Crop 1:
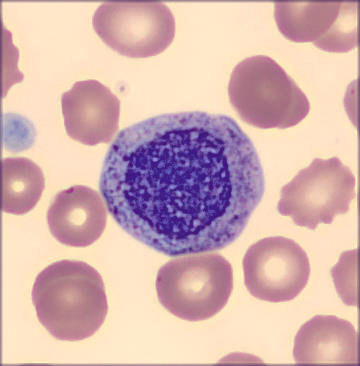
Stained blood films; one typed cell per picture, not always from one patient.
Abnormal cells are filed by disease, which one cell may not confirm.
Myelocyte.
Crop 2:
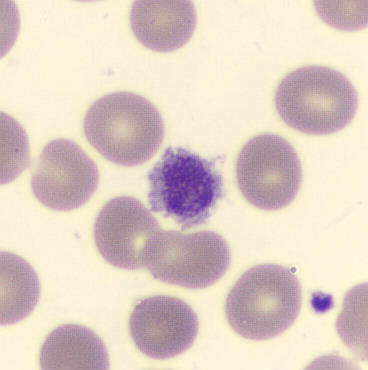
Giant platelet.
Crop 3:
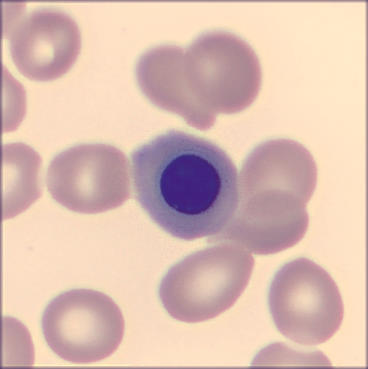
Erythroblast.